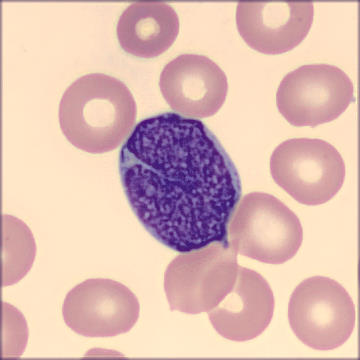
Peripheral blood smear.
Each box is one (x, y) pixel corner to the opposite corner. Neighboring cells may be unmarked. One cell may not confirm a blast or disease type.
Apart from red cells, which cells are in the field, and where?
Undifferentiated blast: (117, 112) to (242, 253)